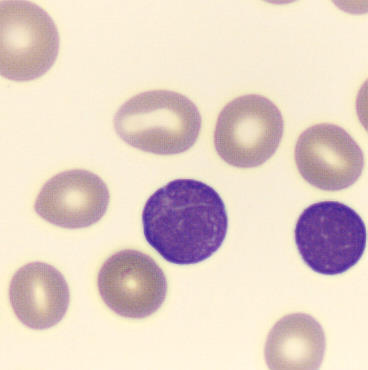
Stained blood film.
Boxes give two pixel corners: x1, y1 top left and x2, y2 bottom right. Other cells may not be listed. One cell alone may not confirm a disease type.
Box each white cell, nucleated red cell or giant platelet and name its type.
Follicular lymphoma cell: x1=140 y1=173 x2=230 y2=265
Follicular lymphoma cell: x1=291 y1=198 x2=367 y2=276